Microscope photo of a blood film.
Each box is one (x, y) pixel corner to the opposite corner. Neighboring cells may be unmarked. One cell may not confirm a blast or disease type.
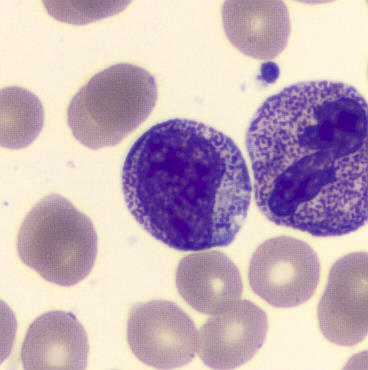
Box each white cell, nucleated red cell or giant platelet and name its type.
Myelocyte: (120, 116) to (254, 253)
Neutrophil: (249, 64) to (363, 246)